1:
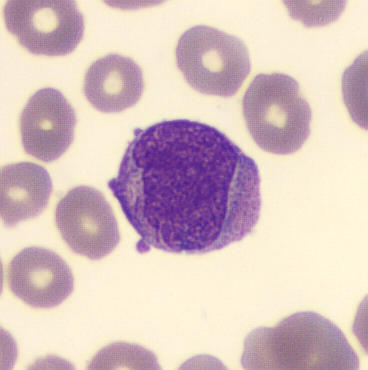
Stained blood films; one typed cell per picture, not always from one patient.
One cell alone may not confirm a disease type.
Acute promyelocytic leukemia (AML-M3) cell.
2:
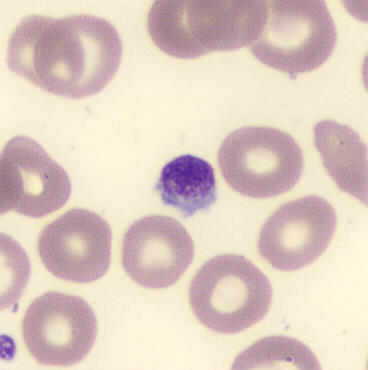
Giant platelet.
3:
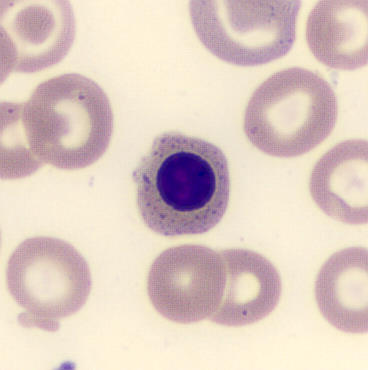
Erythroblast.
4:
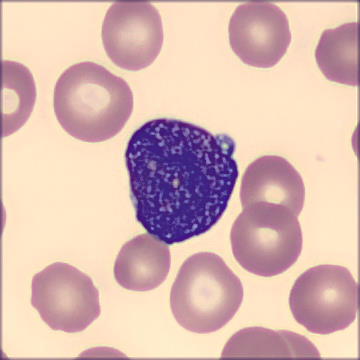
Lymphoblast.
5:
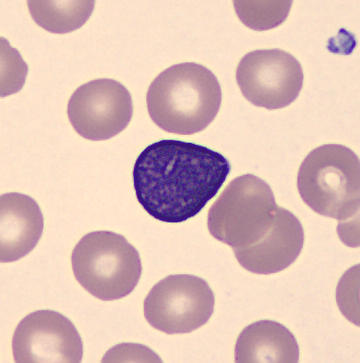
Lymphoblast.
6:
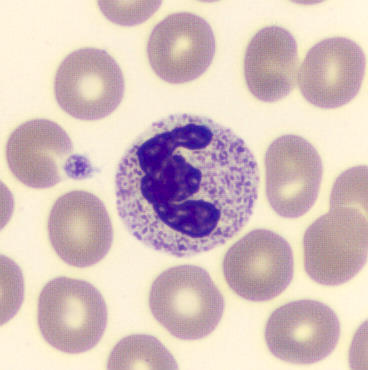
Neutrophil.